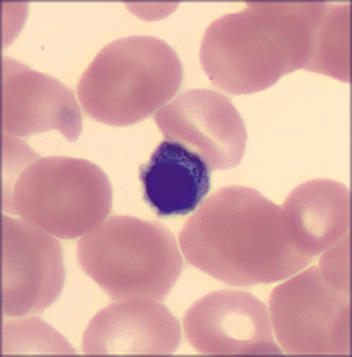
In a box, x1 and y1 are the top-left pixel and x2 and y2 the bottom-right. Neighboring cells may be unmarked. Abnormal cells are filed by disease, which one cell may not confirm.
Blood smear, cell morphology.
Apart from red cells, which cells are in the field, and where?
Erythroblast: x1=138 y1=139 x2=212 y2=215